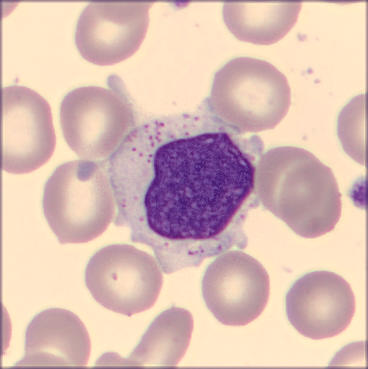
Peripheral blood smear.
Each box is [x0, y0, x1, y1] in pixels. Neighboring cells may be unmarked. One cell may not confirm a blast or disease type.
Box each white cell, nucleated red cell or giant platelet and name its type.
Large granular lymphocyte: [106, 106, 258, 274]